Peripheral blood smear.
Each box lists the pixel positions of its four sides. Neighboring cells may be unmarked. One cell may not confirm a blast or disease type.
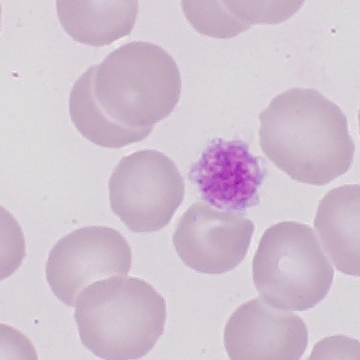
Giant platelet: left=188, top=135, right=264, bottom=212